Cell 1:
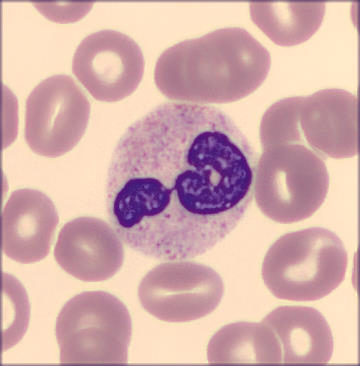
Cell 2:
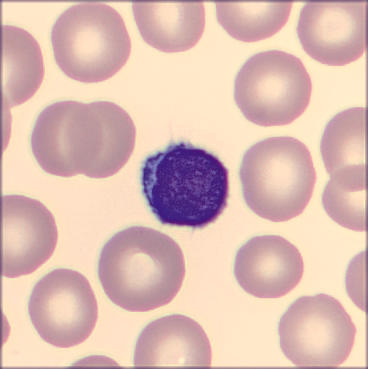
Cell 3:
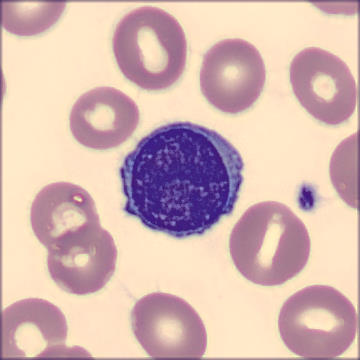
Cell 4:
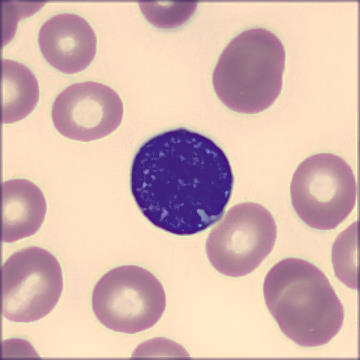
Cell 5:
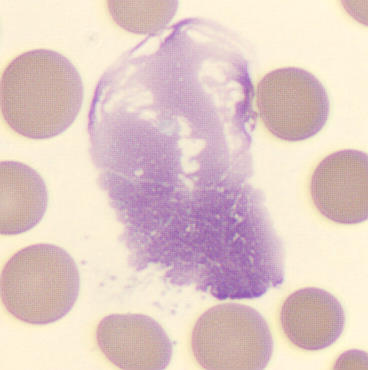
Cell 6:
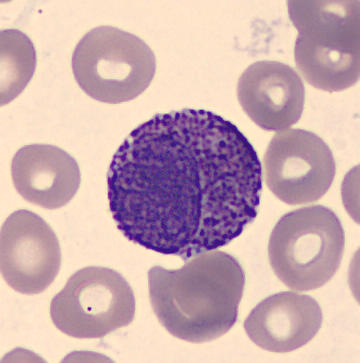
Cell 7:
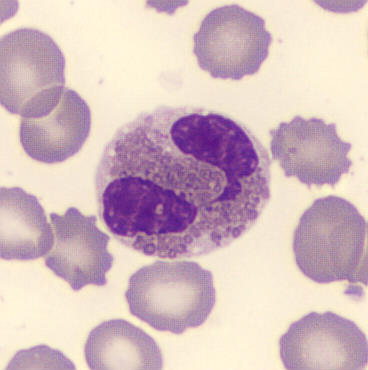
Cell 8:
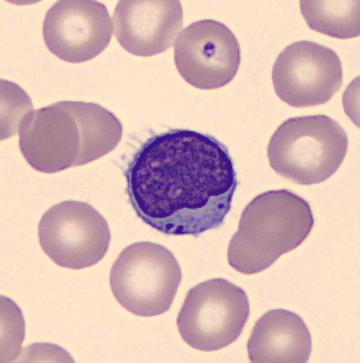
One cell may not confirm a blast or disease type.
Stained blood films; one typed cell per picture, not always from one patient.
Cell 1: neutrophil
Cell 2: lymphocyte
Cell 3: lymphocyte
Cell 4: undifferentiated blast
Cell 5: lysed cell
Cell 6: acute promyelocytic leukemia (AML-M3) cell
Cell 7: eosinophil
Cell 8: large granular lymphocyte